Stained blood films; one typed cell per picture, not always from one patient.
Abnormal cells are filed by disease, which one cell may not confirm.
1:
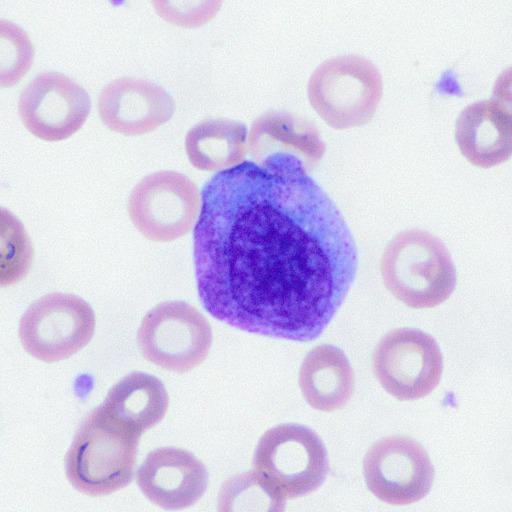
Promyelocyte.
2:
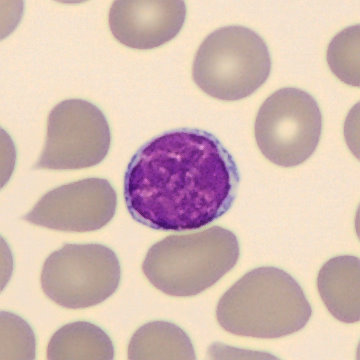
Chronic lymphocytic leukemia cell.
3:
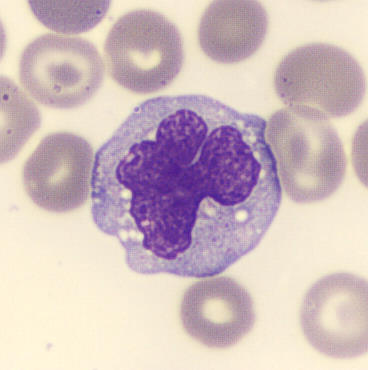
Monocyte.
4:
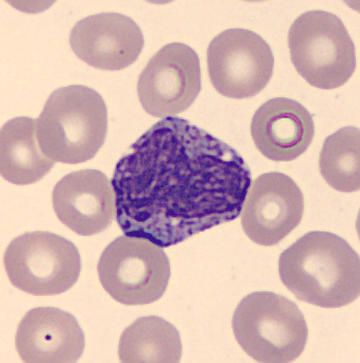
Metamyelocyte.
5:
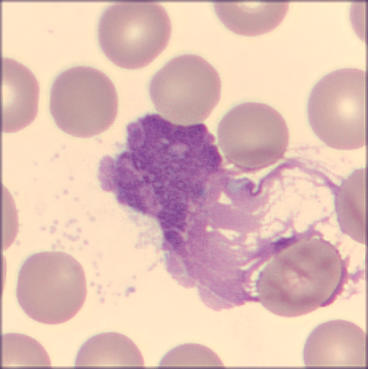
Lysed cell.
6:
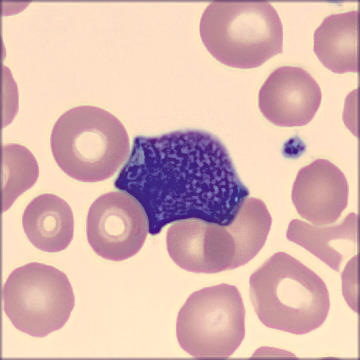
Lymphoblast.
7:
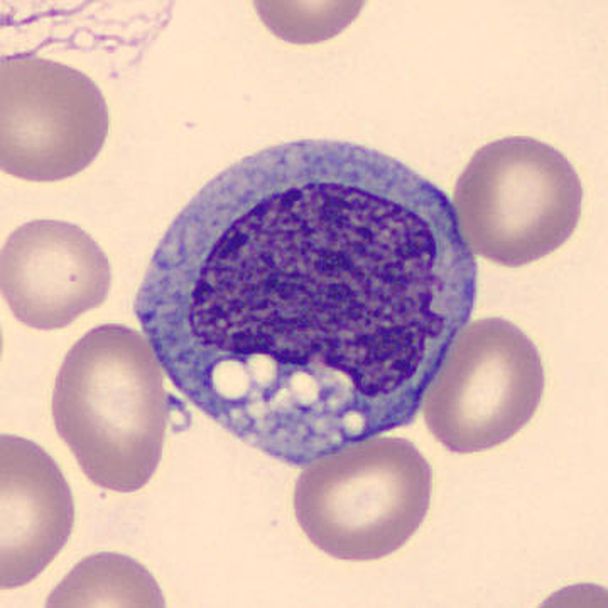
Monoblast.
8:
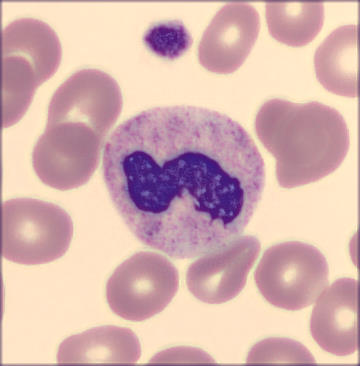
Neutrophil.